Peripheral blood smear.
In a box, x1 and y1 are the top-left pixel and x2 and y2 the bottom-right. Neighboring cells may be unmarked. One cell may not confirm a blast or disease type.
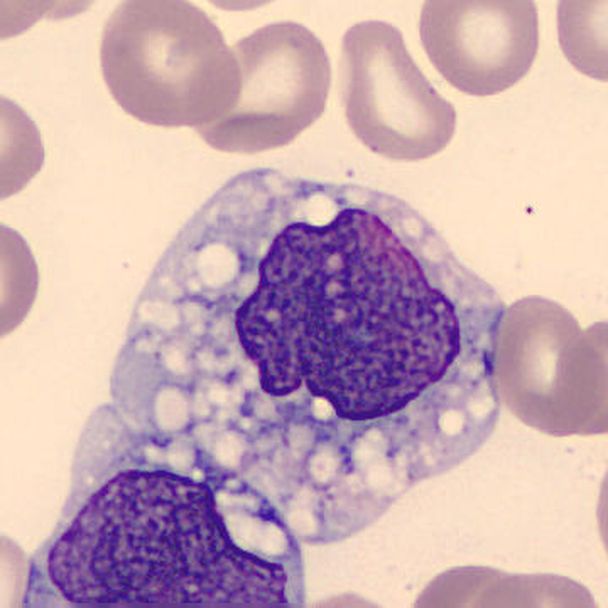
Monocyte: x1=93 y1=165 x2=509 y2=566